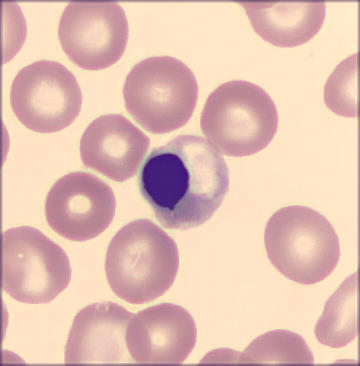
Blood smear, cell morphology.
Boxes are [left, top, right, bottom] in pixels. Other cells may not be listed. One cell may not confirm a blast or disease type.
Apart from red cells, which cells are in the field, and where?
Erythroblast: [139, 131, 229, 227]